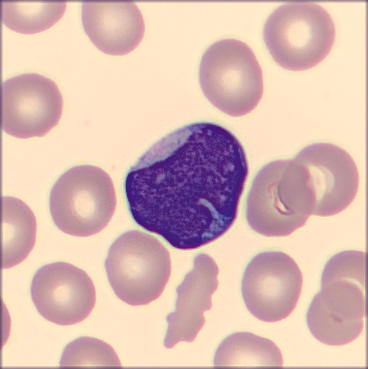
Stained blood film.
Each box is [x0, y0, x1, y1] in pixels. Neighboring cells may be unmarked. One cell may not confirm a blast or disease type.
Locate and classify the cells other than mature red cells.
Lymphoblast: [122, 119, 250, 251]